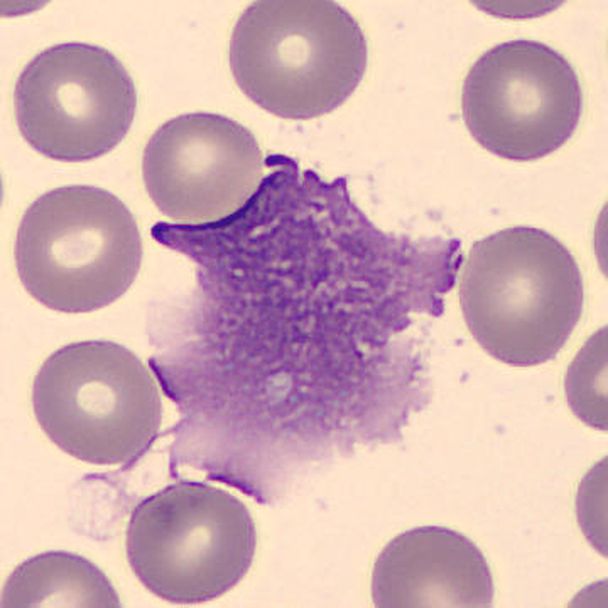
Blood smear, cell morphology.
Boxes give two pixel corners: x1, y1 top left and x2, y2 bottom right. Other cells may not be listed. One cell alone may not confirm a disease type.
Lysed cell: x1=145 y1=153 x2=452 y2=499